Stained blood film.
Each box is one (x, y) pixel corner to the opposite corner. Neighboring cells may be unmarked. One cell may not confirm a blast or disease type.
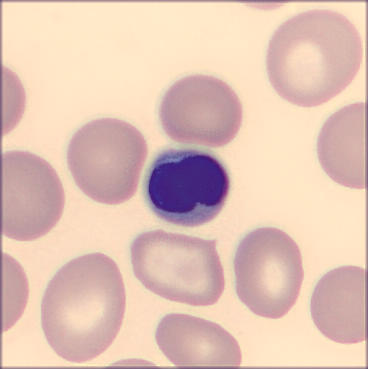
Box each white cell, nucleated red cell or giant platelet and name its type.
Erythroblast: (141, 145) to (232, 228)